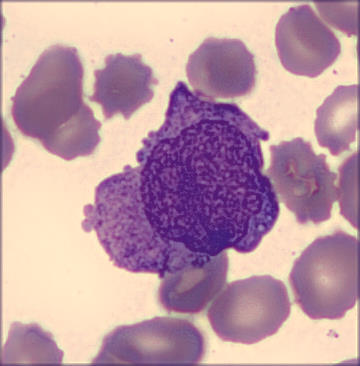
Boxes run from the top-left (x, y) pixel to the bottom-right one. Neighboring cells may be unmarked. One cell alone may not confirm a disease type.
Peripheral blood smear.
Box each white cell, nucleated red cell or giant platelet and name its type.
Acute promyelocytic leukemia (AML-M3) cell: (88, 86) to (276, 307)